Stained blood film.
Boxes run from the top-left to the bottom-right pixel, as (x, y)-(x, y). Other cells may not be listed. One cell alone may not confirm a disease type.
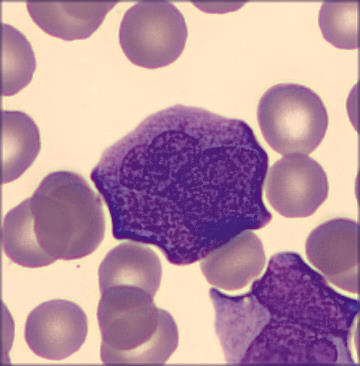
Acute promyelocytic leukemia (AML-M3) cell: (91, 104)-(271, 265)
Acute promyelocytic leukemia (AML-M3) cell: (212, 234)-(356, 361)